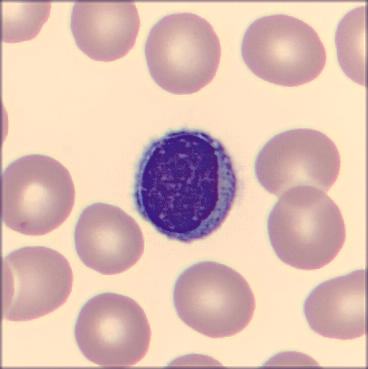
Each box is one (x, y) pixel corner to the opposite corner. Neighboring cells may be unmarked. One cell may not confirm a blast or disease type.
Blood smear, cell morphology.
Lymphocyte: (131, 124) to (239, 243)